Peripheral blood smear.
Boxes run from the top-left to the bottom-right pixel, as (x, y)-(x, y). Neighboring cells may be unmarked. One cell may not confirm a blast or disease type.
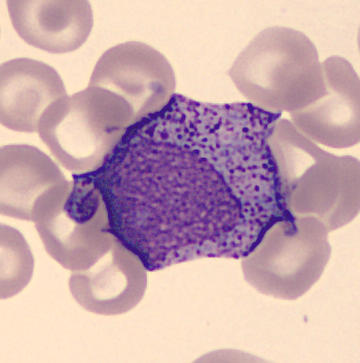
Promyelocyte: (92, 88)-(288, 272)